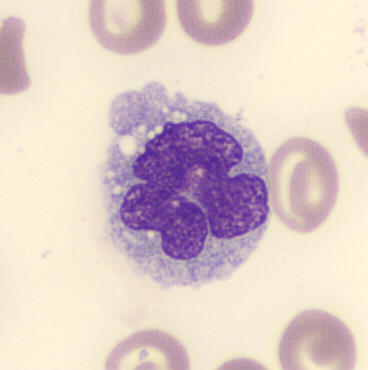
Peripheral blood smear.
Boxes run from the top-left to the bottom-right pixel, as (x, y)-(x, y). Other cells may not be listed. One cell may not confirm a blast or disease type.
Monocyte: (96, 82)-(273, 293)